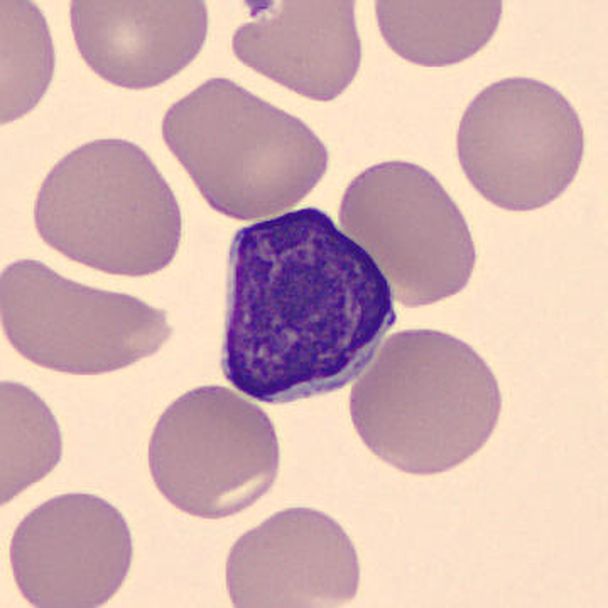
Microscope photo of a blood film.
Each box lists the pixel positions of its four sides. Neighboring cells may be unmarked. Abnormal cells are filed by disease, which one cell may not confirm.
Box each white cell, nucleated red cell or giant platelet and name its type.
Chronic lymphocytic leukemia cell: left=218, top=203, right=397, bottom=407